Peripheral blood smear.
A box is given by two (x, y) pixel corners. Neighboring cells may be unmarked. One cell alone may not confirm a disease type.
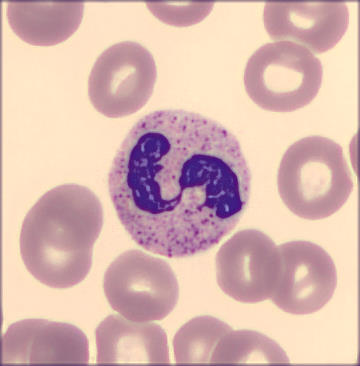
Neutrophil: (105, 108)-(250, 260)